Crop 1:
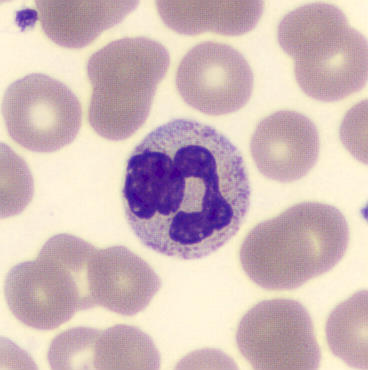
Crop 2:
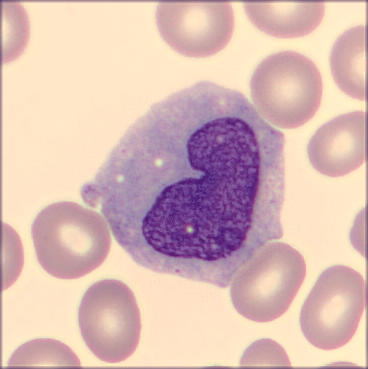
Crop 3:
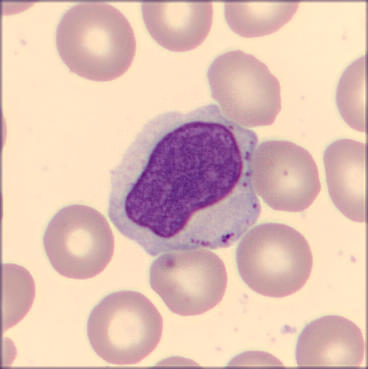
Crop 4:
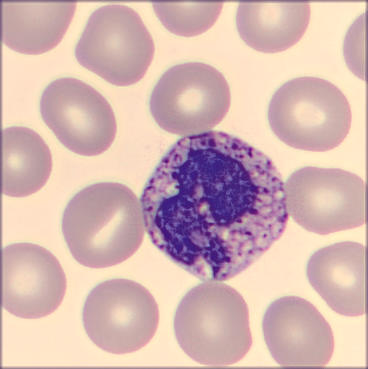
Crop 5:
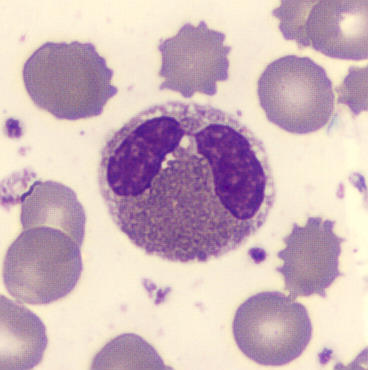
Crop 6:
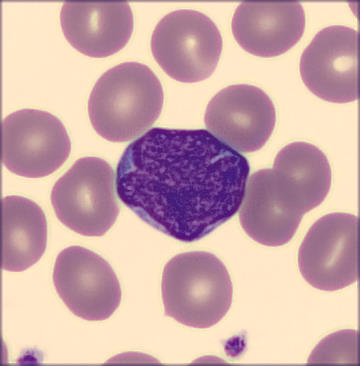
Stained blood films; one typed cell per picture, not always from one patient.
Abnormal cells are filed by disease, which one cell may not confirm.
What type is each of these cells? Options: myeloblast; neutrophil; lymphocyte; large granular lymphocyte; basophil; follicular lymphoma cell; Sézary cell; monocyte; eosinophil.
Crop 1: neutrophil
Crop 2: monocyte
Crop 3: large granular lymphocyte
Crop 4: basophil
Crop 5: eosinophil
Crop 6: follicular lymphoma cell